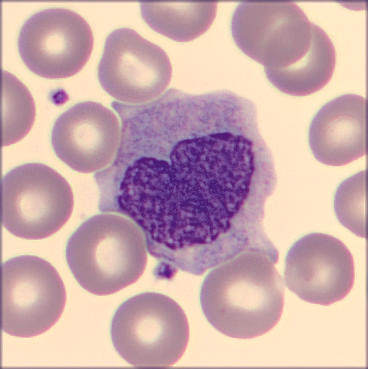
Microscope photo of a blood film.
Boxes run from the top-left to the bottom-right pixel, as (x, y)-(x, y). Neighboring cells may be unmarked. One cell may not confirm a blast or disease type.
(96, 88)-(277, 278): monocyte